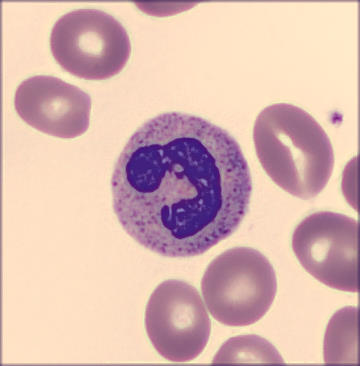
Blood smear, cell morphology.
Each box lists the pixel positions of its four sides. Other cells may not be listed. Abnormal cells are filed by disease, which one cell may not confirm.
Neutrophil: left=110, top=110, right=252, bottom=260